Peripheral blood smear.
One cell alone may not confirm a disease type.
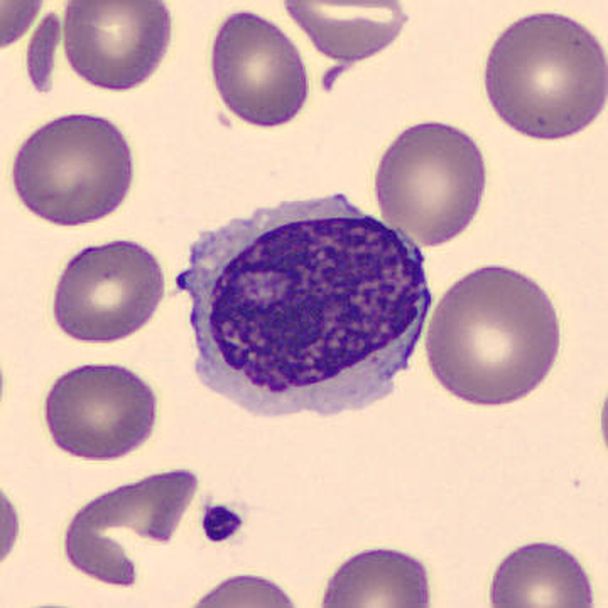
This is a marginal zone lymphoma cell.